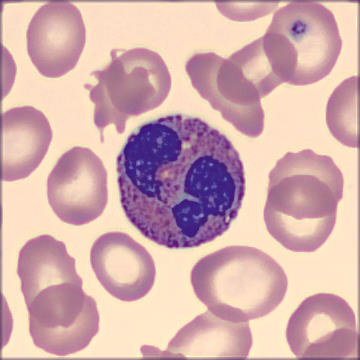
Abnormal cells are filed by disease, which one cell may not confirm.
Blood smear, cell morphology.
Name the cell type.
Eosinophil.